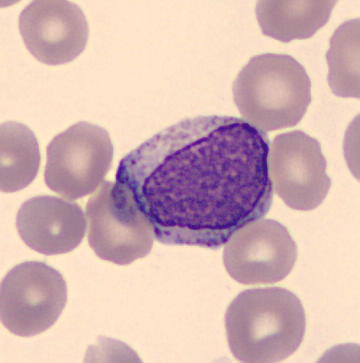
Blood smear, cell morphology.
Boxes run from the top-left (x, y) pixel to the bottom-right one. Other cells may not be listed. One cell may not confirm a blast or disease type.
(114, 111) to (272, 251): myelocyte